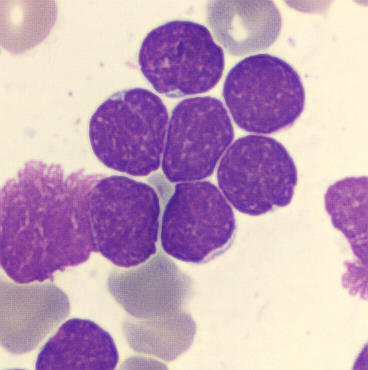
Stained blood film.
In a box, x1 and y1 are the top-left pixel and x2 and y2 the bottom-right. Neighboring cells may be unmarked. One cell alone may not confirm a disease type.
Follicular lymphoma cell: x1=81 y1=171 x2=161 y2=267
Follicular lymphoma cell: x1=87 y1=86 x2=168 y2=176
Follicular lymphoma cell: x1=136 y1=17 x2=223 y2=98
Erythroblast: x1=160 y1=180 x2=237 y2=265
Follicular lymphoma cell: x1=215 y1=134 x2=299 y2=216
Follicular lymphoma cell: x1=228 y1=40 x2=305 y2=144
6 cells are marked: follicular lymphoma cell (5) and erythroblast (1).